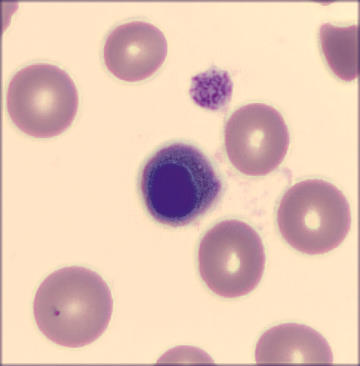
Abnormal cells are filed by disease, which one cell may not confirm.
Peripheral blood smear.
Erythroblast.